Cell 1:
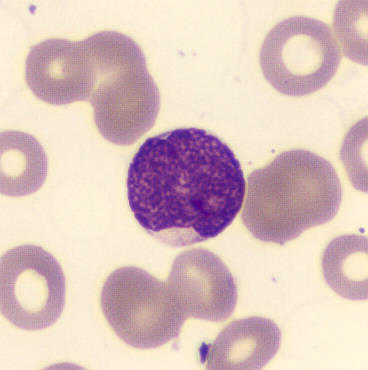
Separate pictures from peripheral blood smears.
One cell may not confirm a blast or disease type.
Myeloblast.
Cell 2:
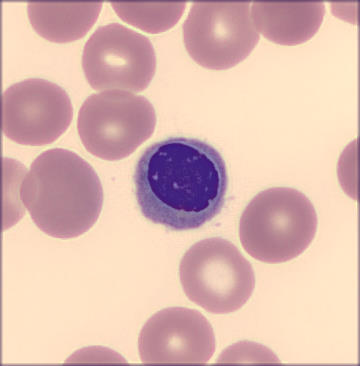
Erythroblast.
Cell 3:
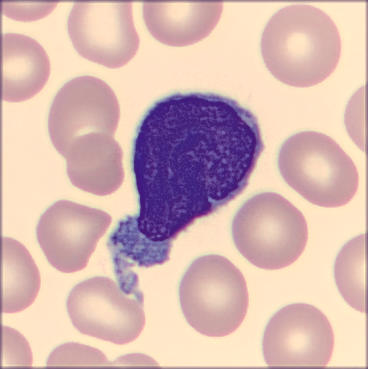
Sézary cell.
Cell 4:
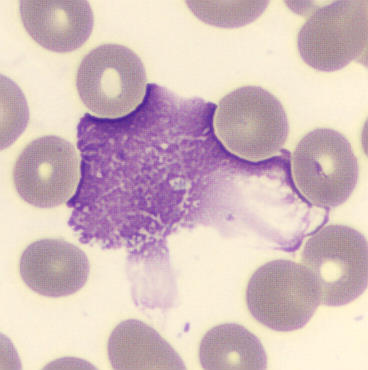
Lysed cell.
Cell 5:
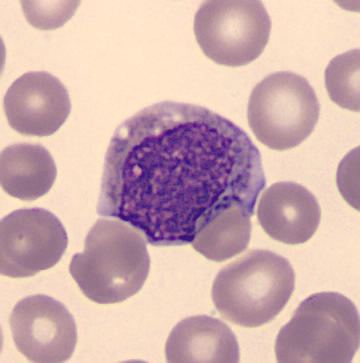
Myelocyte.
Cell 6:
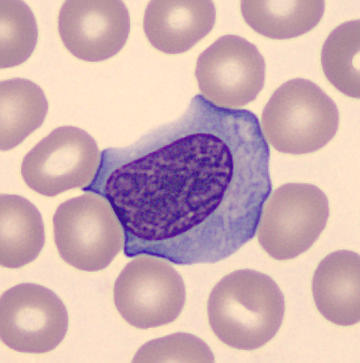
Hyperbasophilic/activated lymphocyte.
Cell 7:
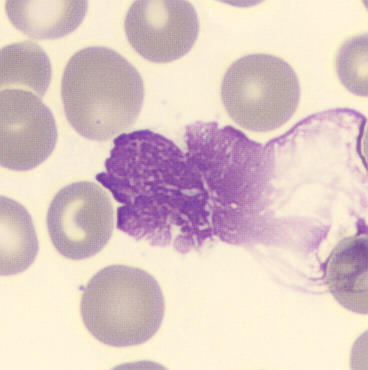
Lysed cell.
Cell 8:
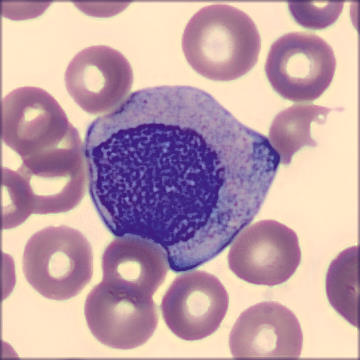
Acute promyelocytic leukemia (AML-M3) cell.